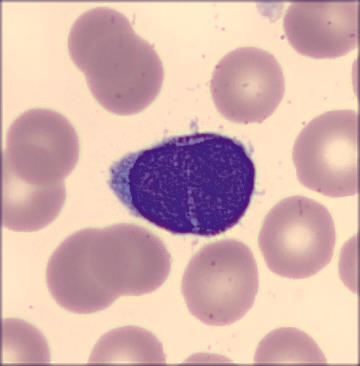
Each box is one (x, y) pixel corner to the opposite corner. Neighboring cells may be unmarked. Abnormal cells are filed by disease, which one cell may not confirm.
Blood smear, cell morphology.
Acute promyelocytic leukemia (AML-M3) cell: (108, 131) to (257, 238)